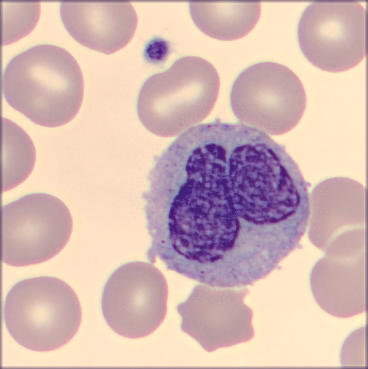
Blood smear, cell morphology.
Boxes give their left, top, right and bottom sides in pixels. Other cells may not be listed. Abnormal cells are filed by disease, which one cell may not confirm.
left=143, top=119, right=310, bottom=291: monocyte